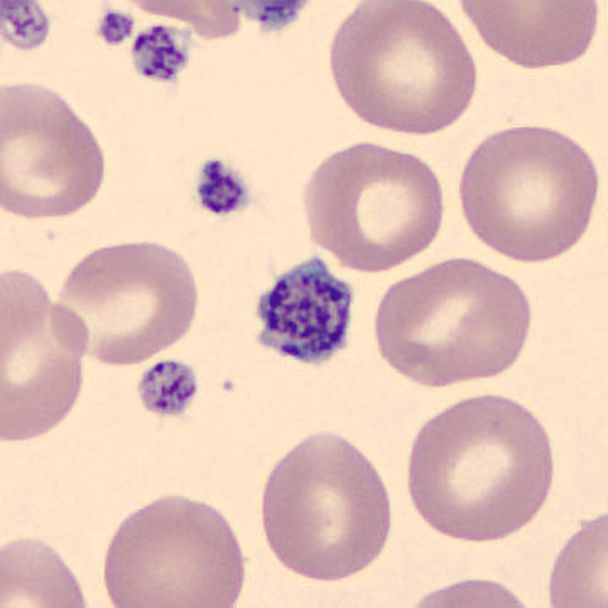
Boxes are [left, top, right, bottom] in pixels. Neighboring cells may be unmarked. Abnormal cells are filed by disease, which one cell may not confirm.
Blood smear, cell morphology.
Giant platelet: [231, 0, 318, 29]